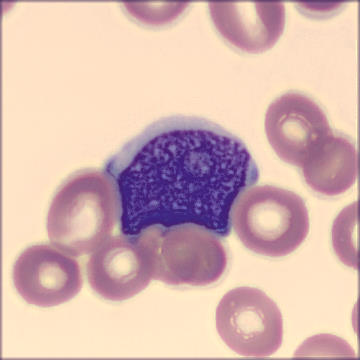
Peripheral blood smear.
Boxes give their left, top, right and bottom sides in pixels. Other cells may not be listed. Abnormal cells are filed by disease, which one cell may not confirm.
left=102, top=113, right=258, bottom=283: undifferentiated blast